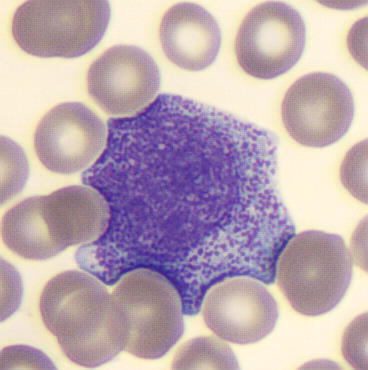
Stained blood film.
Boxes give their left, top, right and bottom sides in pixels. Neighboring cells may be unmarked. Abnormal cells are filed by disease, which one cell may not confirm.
left=77, top=87, right=294, bottom=315: promyelocyte